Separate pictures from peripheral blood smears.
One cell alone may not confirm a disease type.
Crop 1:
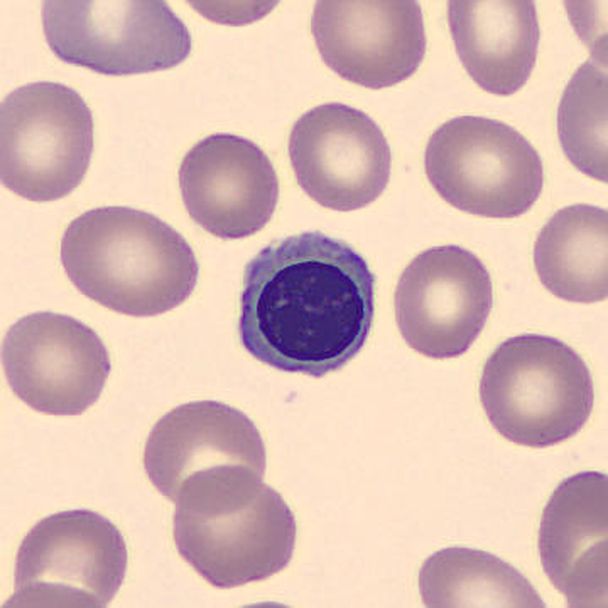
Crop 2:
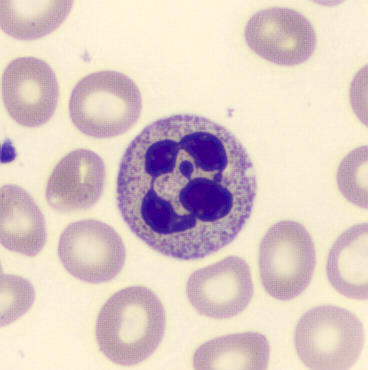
Crop 1: erythroblast
Crop 2: neutrophil